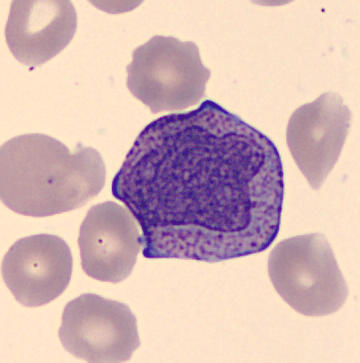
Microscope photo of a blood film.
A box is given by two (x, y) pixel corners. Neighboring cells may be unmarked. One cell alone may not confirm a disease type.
Acute promyelocytic leukemia (AML-M3) cell: (111, 98)-(285, 264)